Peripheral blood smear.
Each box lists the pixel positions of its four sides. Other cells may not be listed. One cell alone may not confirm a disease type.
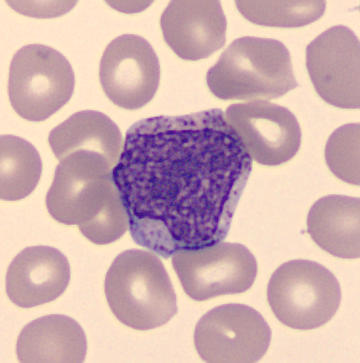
left=111, top=107, right=253, bottom=258: myelocyte